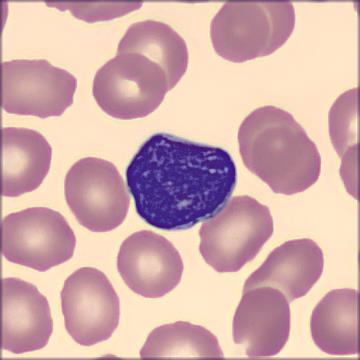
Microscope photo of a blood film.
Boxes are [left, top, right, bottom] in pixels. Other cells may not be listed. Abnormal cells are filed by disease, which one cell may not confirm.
[125, 130, 237, 231]: chronic lymphocytic leukemia cell